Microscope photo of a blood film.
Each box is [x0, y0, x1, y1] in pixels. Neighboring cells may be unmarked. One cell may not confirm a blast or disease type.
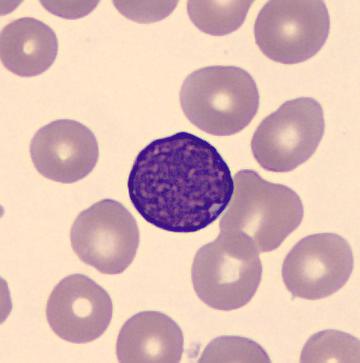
Lymphoblast: [125, 130, 234, 234]